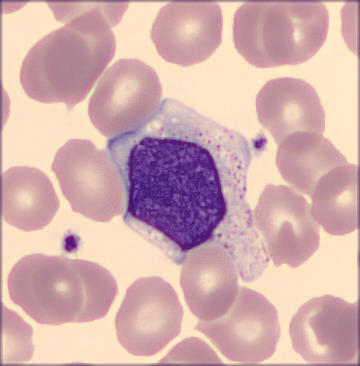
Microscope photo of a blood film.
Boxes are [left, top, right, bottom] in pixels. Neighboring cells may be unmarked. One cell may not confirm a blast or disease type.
Large granular lymphocyte: [106, 98, 247, 266]